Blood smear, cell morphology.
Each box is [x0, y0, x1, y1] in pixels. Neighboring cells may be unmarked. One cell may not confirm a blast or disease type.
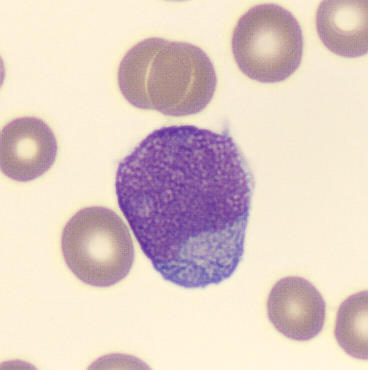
Undifferentiated blast: [112, 123, 258, 290]